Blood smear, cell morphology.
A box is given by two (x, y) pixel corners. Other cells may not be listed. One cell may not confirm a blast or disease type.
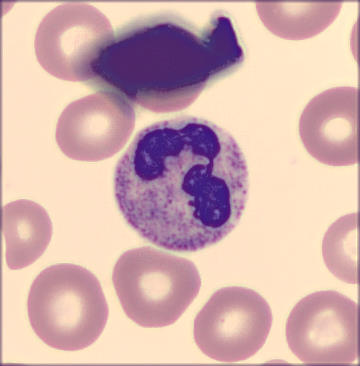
Neutrophil: (112, 115)-(250, 254)